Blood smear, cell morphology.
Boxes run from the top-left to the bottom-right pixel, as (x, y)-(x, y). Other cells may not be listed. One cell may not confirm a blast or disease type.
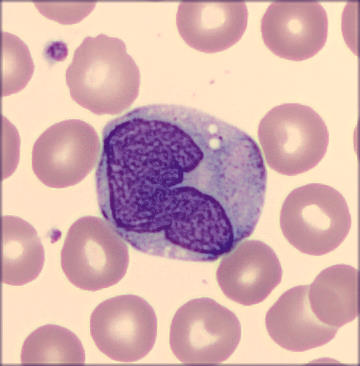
(94, 101)-(269, 263): monocyte